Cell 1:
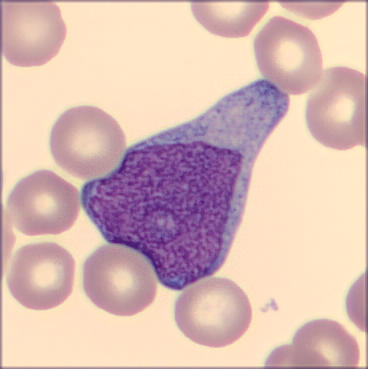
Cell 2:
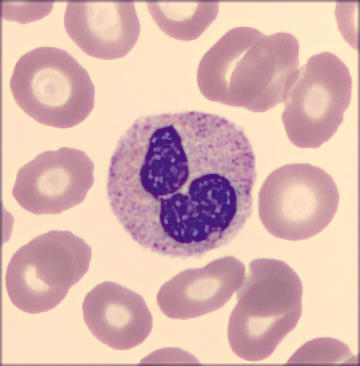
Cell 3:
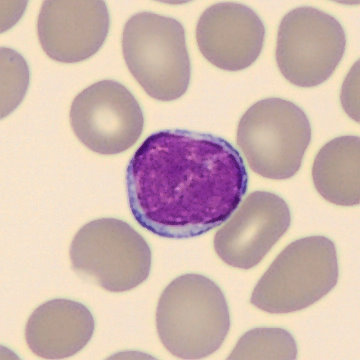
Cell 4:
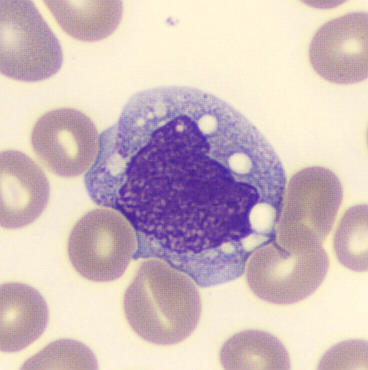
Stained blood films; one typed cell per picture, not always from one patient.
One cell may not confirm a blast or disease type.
Cell 1: myeloblast
Cell 2: neutrophil
Cell 3: chronic lymphocytic leukemia cell
Cell 4: monocyte